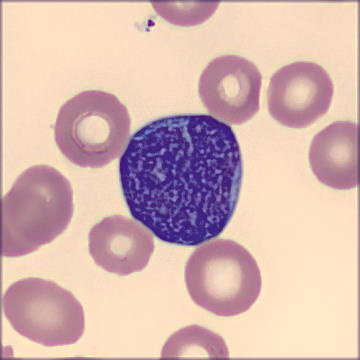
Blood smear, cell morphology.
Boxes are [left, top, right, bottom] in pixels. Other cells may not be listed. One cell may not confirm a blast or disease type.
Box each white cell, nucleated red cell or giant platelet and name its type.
Undifferentiated blast: [118, 112, 247, 248]